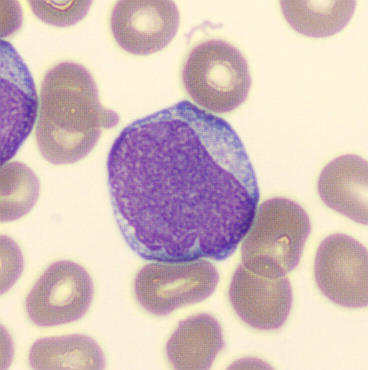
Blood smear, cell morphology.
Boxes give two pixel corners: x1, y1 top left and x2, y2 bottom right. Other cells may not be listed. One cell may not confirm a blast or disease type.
Monoblast: x1=0 y1=30 x2=40 y2=177
Monoblast: x1=102 y1=97 x2=262 y2=266